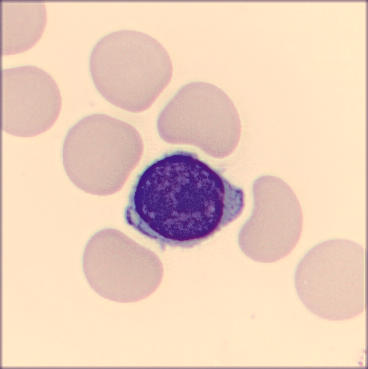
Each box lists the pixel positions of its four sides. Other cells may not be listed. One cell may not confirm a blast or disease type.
Blood smear, cell morphology.
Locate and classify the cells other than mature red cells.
Lymphocyte: left=124, top=148, right=244, bottom=248